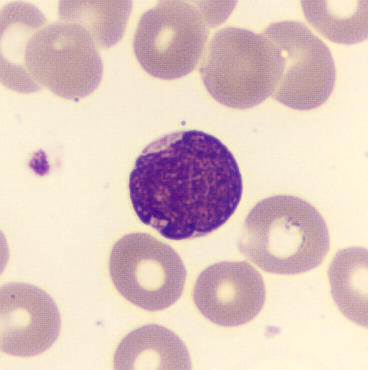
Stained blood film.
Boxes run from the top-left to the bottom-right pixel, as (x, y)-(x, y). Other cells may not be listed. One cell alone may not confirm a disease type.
Myeloblast: (127, 127)-(244, 240)